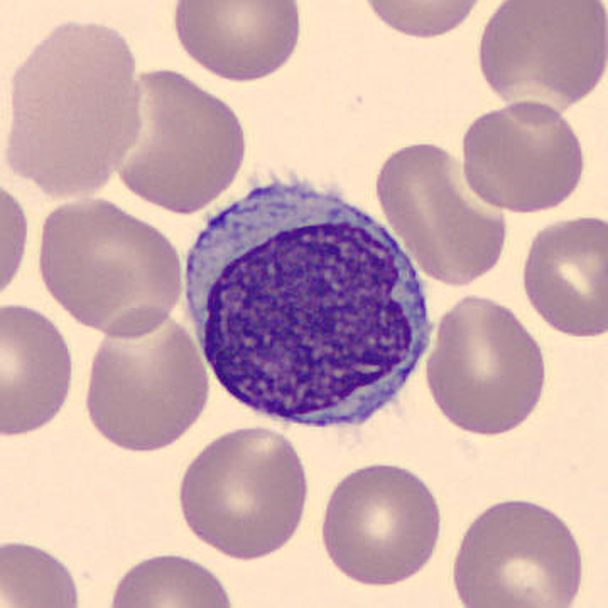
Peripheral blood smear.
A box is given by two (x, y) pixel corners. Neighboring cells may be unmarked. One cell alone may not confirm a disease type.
Marginal zone lymphoma cell: (184, 174)-(431, 428)